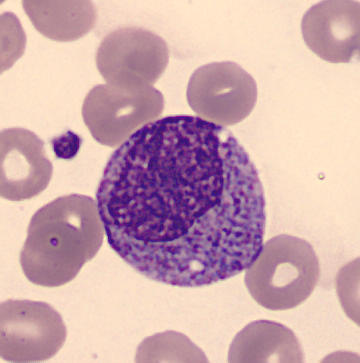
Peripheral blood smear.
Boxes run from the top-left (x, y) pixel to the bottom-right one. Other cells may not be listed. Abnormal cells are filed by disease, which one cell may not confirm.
Myelocyte: (93, 113) to (266, 291)